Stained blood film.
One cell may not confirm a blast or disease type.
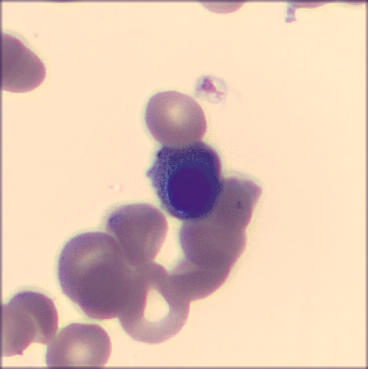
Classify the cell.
Erythroblast.